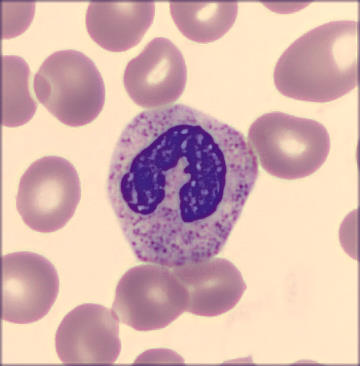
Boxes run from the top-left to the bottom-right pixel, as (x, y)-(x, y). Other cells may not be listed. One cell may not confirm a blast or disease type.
Peripheral blood smear.
(104, 104)-(257, 267): neutrophil